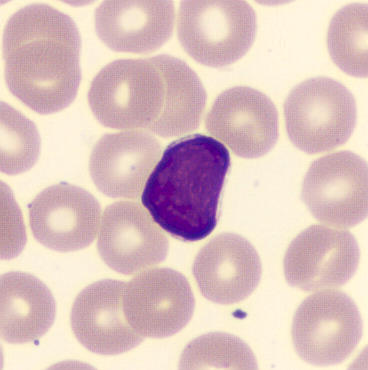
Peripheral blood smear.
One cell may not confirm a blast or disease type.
Classified as a follicular lymphoma cell.